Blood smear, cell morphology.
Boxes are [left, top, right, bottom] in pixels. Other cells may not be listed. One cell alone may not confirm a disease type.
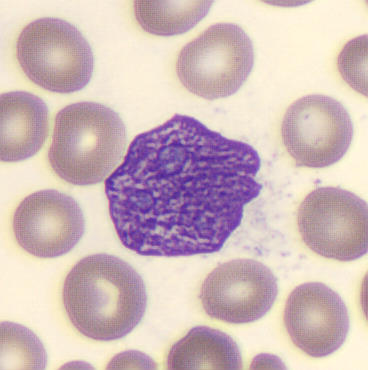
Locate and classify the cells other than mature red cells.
Lysed cell: [101, 112, 263, 261]